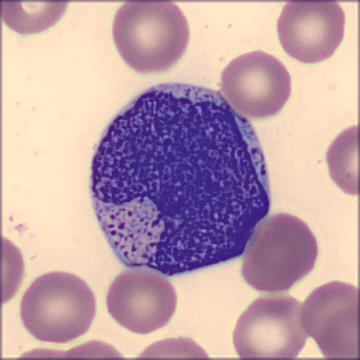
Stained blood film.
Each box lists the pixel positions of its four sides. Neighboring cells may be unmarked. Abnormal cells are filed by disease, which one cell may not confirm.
Acute promyelocytic leukemia (AML-M3) cell: left=87, top=79, right=269, bottom=278